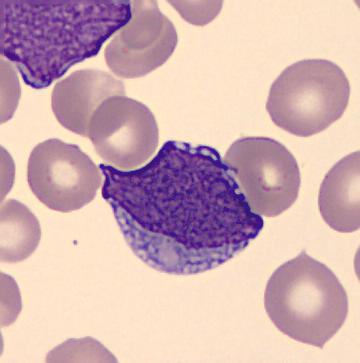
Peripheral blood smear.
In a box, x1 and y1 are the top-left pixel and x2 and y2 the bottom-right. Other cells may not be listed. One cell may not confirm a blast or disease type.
x1=0 y1=0 x2=138 y2=90: myeloblast
x1=99 y1=138 x2=261 y2=276: myeloblast